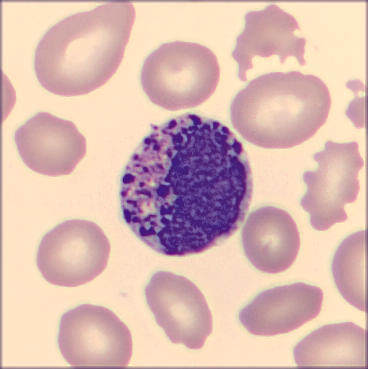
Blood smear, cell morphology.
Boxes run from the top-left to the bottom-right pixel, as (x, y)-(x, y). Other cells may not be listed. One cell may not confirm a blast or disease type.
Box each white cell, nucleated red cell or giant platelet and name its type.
Basophil: (115, 111)-(254, 259)